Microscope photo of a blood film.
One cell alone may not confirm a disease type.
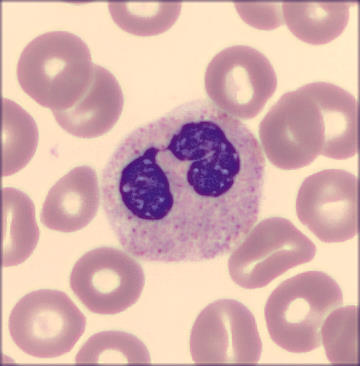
The cell is a neutrophil.